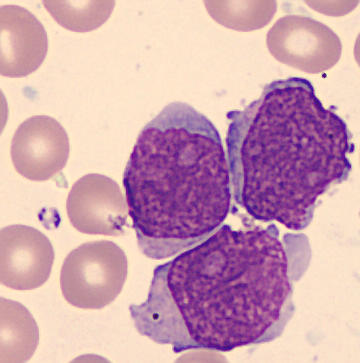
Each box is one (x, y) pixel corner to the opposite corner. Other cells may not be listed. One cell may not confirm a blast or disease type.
Blood smear, cell morphology.
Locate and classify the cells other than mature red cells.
3 cells are marked: lymphoblast (3).
Lymphoblast: (120, 101) to (233, 259)
Lymphoblast: (130, 227) to (292, 358)
Lymphoblast: (222, 77) to (353, 231)